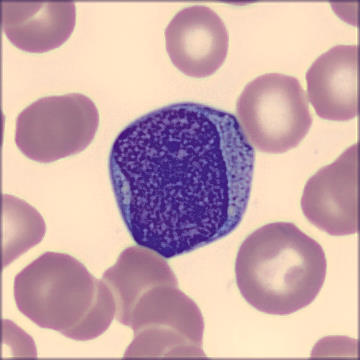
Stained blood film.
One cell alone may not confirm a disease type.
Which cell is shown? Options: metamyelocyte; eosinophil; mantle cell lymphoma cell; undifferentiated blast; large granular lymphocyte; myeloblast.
Myeloblast.